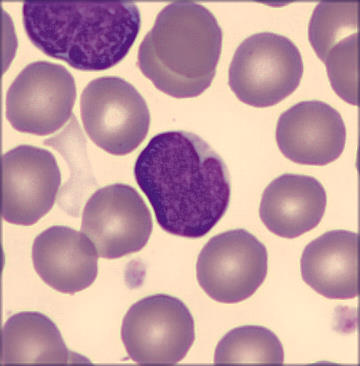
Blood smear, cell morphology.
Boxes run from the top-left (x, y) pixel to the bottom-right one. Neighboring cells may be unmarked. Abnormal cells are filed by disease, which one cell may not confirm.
(133, 128) to (231, 238): follicular lymphoma cell